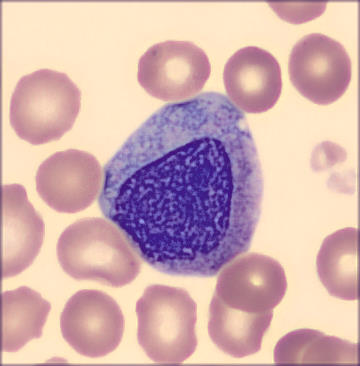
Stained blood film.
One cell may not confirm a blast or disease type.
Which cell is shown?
Myelocyte.